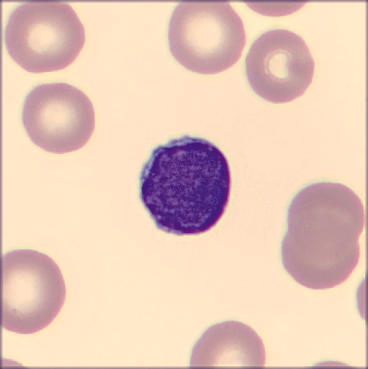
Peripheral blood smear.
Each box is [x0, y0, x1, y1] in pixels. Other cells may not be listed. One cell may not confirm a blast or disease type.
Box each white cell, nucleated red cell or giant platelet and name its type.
Chronic lymphocytic leukemia cell: [136, 133, 232, 236]